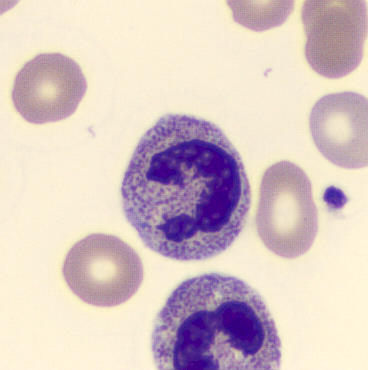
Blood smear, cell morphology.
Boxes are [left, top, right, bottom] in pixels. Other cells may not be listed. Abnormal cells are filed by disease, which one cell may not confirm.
Neutrophil: [119, 111, 254, 264]
Neutrophil: [146, 277, 303, 366]